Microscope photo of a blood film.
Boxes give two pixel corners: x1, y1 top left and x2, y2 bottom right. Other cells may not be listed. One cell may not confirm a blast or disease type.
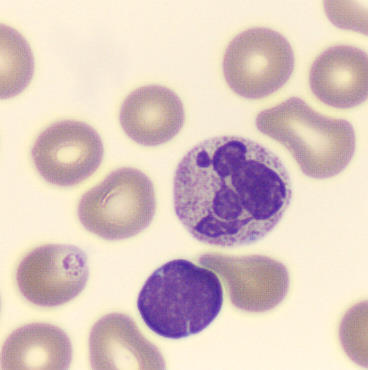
Follicular lymphoma cell: x1=134 y1=256 x2=223 y2=340
Neutrophil: x1=141 y1=122 x2=289 y2=216